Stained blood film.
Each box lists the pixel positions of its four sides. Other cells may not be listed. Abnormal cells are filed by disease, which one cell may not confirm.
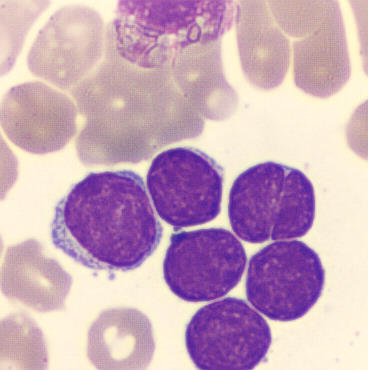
Follicular lymphoma cell: left=49, top=169, right=162, bottom=273
Follicular lymphoma cell: left=147, top=145, right=224, bottom=229
Follicular lymphoma cell: left=161, top=226, right=246, bottom=303
Follicular lymphoma cell: left=224, top=159, right=317, bottom=243
Follicular lymphoma cell: left=244, top=239, right=328, bottom=321
5 cells are marked: follicular lymphoma cell (5).